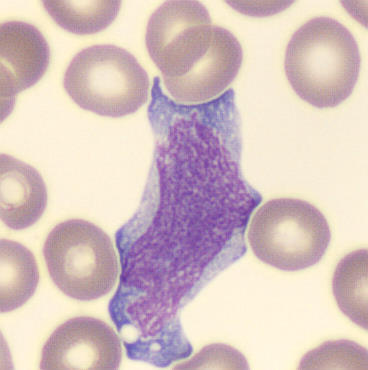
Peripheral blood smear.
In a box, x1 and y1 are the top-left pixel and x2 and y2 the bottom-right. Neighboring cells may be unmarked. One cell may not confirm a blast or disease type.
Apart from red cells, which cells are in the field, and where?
Undifferentiated blast: x1=101 y1=72 x2=262 y2=360